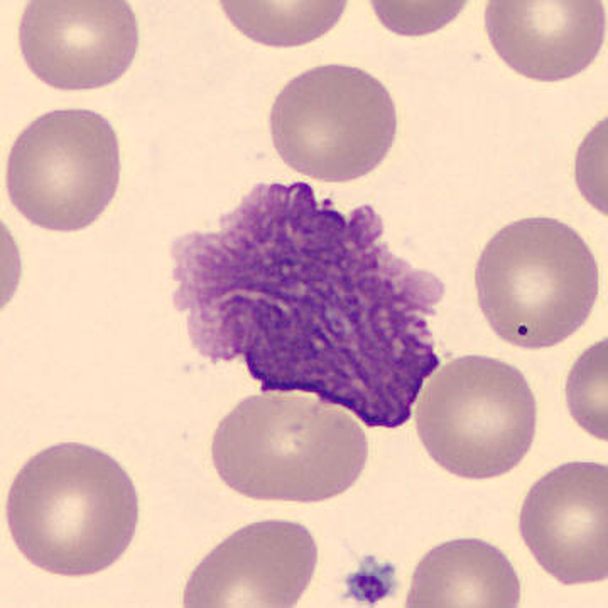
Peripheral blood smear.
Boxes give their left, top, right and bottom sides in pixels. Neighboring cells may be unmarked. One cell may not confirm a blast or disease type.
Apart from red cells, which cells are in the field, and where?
Lysed cell: left=168, top=180, right=443, bottom=432